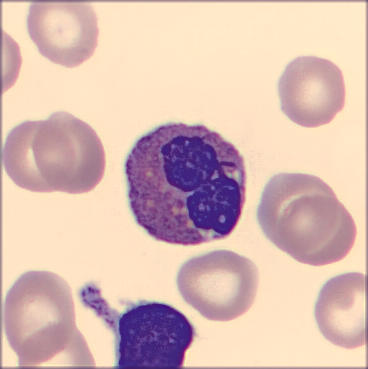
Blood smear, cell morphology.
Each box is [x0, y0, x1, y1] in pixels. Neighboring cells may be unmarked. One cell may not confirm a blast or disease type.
Large granular lymphocyte: [69, 261, 197, 360]
Eosinophil: [122, 119, 247, 246]